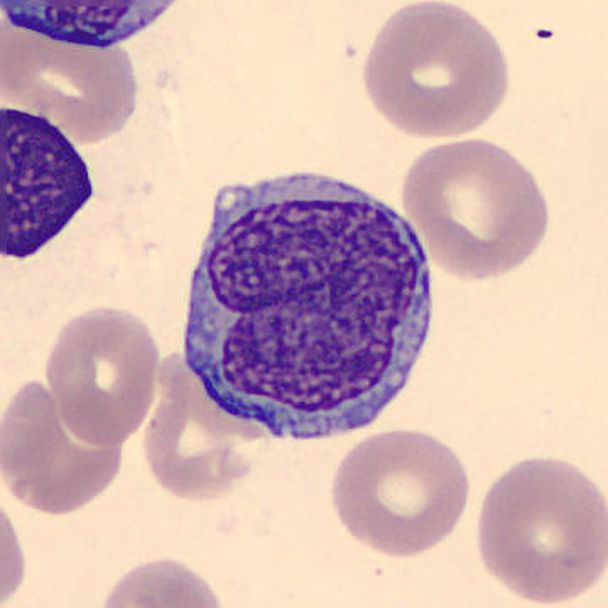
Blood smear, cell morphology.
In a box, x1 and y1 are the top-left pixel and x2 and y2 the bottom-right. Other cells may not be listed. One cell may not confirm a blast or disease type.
Monoblast: x1=180 y1=170 x2=436 y2=440